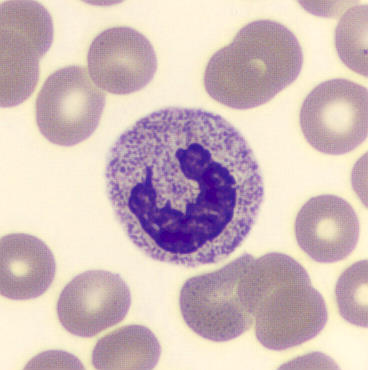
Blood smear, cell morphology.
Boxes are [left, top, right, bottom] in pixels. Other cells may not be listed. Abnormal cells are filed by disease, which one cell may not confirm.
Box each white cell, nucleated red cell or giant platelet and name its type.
Neutrophil: [102, 104, 266, 270]